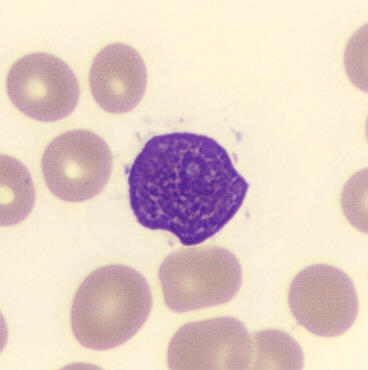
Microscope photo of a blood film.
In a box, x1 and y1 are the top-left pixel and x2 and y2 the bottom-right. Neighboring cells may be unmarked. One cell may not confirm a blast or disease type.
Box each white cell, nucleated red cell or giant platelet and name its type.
Lysed cell: x1=125 y1=128 x2=249 y2=247